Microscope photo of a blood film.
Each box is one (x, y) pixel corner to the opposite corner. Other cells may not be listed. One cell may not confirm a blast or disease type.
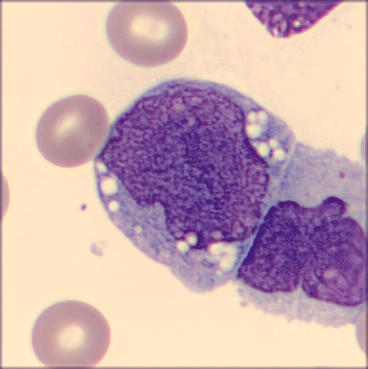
(88, 77) to (359, 325): monoblast
(252, 130) to (354, 330): monocyte